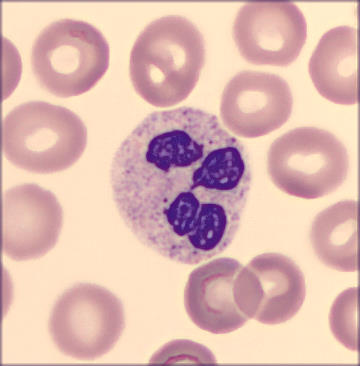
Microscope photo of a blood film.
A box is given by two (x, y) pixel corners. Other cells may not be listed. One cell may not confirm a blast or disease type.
Neutrophil: (108, 106)-(252, 267)